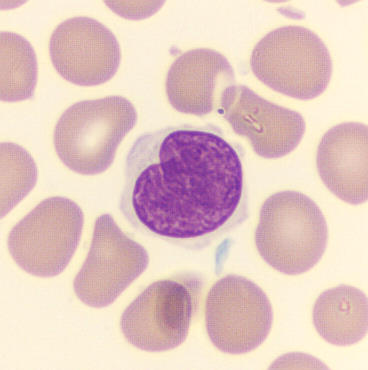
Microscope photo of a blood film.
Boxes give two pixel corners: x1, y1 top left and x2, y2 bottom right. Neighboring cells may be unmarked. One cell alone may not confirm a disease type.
Sézary cell: x1=120 y1=124 x2=249 y2=249